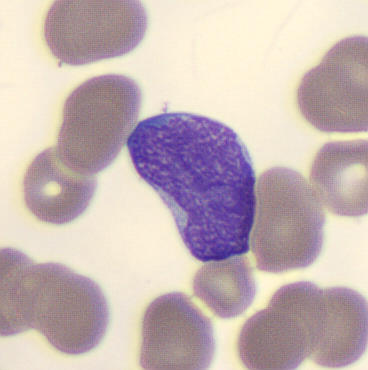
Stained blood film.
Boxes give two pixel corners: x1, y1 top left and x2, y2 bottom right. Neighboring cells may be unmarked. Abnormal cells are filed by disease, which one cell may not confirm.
x1=126 y1=106 x2=260 y2=264: undifferentiated blast